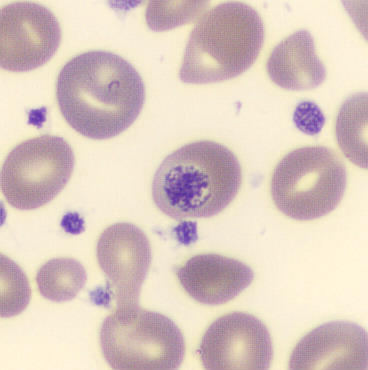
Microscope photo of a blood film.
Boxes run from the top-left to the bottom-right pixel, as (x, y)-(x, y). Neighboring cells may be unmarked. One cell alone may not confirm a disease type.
(255, 74)-(345, 156): giant platelet